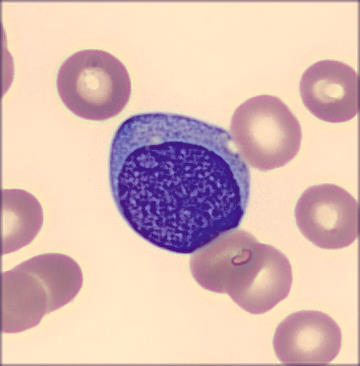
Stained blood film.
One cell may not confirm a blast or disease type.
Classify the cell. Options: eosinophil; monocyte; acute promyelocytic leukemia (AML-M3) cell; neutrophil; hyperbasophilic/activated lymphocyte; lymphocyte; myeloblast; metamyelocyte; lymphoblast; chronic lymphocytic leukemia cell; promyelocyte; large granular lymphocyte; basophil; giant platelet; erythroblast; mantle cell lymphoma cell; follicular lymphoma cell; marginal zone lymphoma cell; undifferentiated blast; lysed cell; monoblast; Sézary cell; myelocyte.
The cell is a myeloblast.